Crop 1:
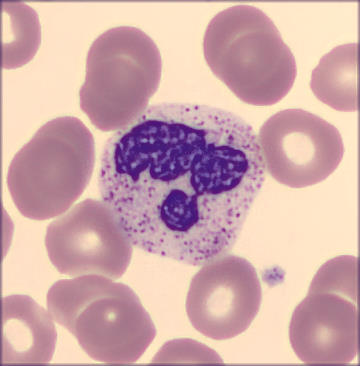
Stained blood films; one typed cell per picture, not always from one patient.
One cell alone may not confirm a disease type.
Neutrophil.
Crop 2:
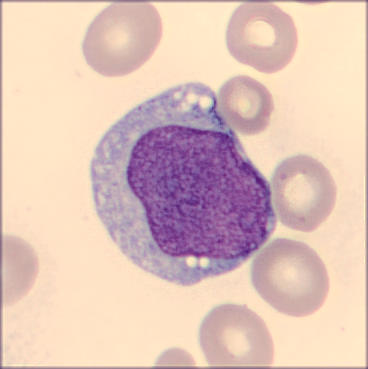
Monoblast.
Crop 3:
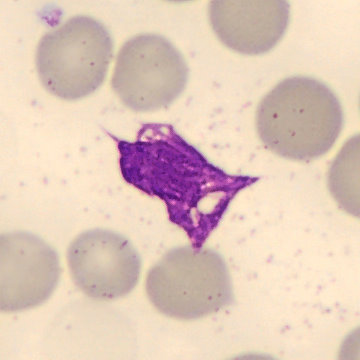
Lysed cell.